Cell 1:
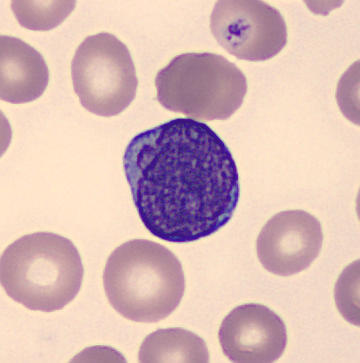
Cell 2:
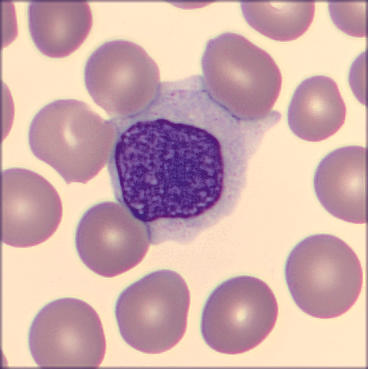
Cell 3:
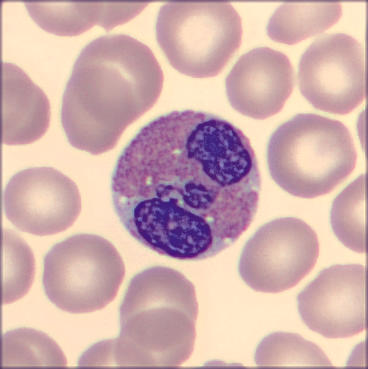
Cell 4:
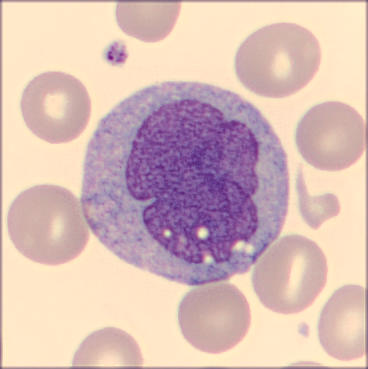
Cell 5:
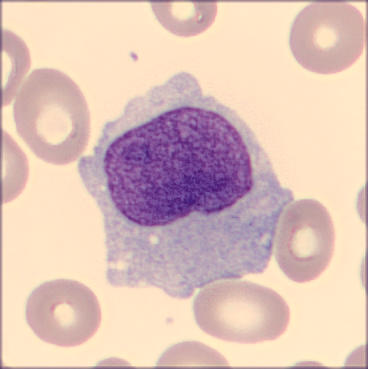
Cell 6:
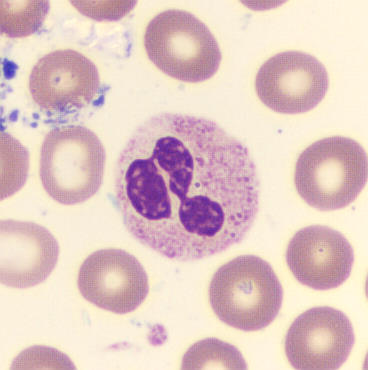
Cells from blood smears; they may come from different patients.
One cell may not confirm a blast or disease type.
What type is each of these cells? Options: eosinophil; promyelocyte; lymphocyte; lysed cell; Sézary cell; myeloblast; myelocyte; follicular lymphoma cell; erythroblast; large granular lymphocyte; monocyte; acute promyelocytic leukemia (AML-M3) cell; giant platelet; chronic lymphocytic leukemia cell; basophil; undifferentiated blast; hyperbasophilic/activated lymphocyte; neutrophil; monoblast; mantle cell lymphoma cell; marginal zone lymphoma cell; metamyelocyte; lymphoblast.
Cell 1: lymphoblast
Cell 2: hyperbasophilic/activated lymphocyte
Cell 3: eosinophil
Cell 4: monoblast
Cell 5: monoblast
Cell 6: neutrophil